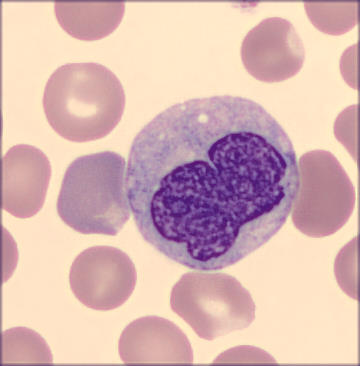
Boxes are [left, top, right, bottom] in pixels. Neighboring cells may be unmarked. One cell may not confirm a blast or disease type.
Peripheral blood smear.
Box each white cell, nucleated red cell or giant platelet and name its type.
Monocyte: [126, 95, 299, 272]